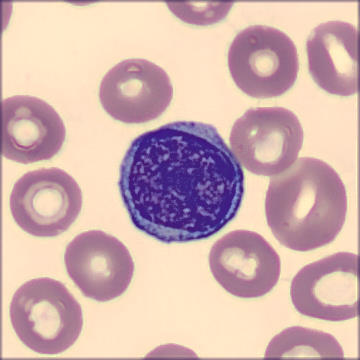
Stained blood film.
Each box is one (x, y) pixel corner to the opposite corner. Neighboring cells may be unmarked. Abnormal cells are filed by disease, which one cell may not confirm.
(117, 119) to (246, 245): mantle cell lymphoma cell